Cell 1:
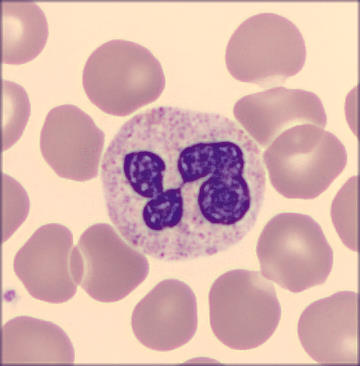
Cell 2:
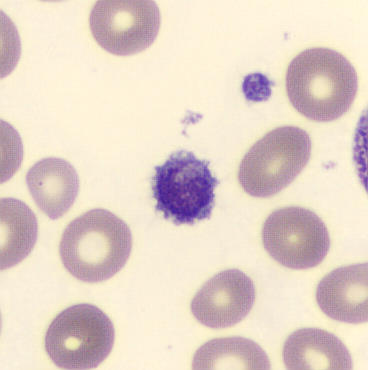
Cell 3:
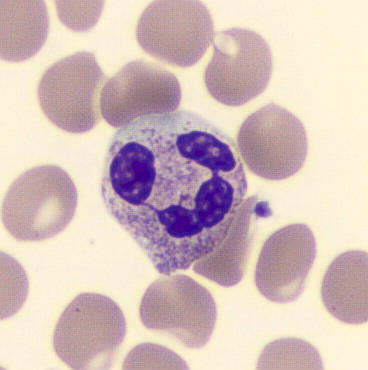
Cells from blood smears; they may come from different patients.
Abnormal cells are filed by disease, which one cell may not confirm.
Cell 1: neutrophil
Cell 2: giant platelet
Cell 3: neutrophil